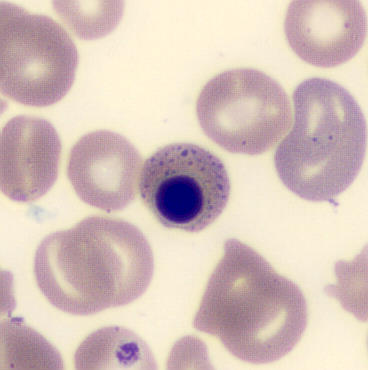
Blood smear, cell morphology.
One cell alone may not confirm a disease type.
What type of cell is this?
Erythroblast.